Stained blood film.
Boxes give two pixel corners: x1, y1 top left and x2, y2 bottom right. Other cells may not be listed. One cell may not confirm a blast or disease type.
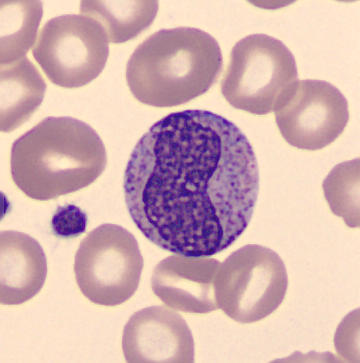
x1=121 y1=106 x2=260 y2=258: metamyelocyte